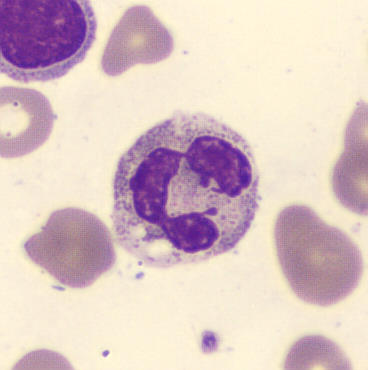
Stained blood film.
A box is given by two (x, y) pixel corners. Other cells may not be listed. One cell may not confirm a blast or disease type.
(109, 109)-(262, 270): neutrophil